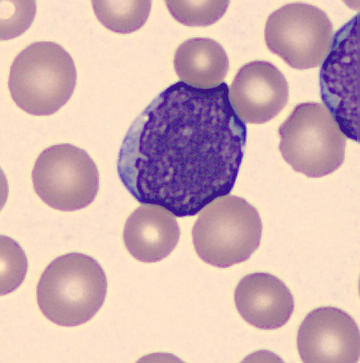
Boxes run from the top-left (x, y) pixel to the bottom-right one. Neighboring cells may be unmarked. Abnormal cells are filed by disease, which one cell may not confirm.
Microscope photo of a blood film.
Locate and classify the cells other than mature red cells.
Lymphoblast: (115, 78) to (250, 219)